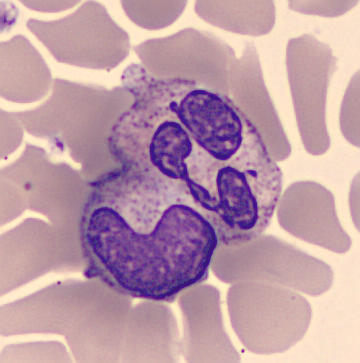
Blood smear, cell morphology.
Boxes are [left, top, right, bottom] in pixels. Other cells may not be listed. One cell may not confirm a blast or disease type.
Metamyelocyte: [75, 164, 221, 301]